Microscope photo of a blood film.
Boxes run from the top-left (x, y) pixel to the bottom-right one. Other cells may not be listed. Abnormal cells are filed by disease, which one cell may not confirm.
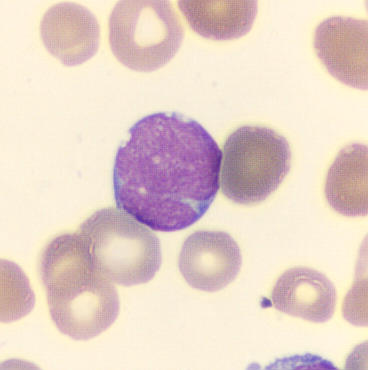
Lymphoblast: (109, 107) to (223, 234)